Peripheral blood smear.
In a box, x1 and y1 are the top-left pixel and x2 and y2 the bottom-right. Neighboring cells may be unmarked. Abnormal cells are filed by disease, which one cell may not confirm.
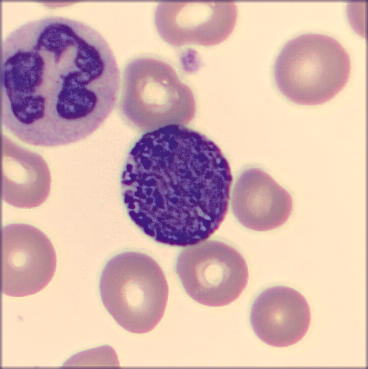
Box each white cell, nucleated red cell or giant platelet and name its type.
Neutrophil: x1=2 y1=14 x2=118 y2=148
Basophil: x1=117 y1=122 x2=233 y2=248